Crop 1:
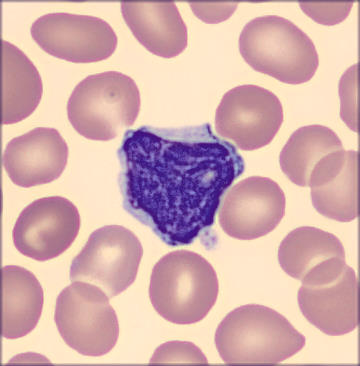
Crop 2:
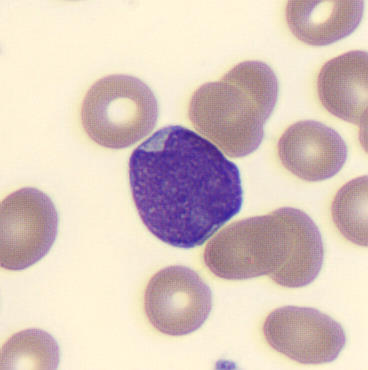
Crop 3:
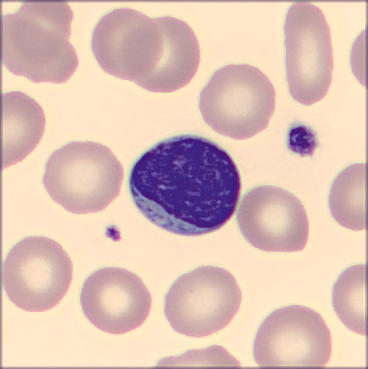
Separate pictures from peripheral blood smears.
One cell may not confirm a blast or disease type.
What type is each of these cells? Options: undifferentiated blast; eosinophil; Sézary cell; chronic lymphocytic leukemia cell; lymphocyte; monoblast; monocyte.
Crop 1: chronic lymphocytic leukemia cell
Crop 2: undifferentiated blast
Crop 3: chronic lymphocytic leukemia cell